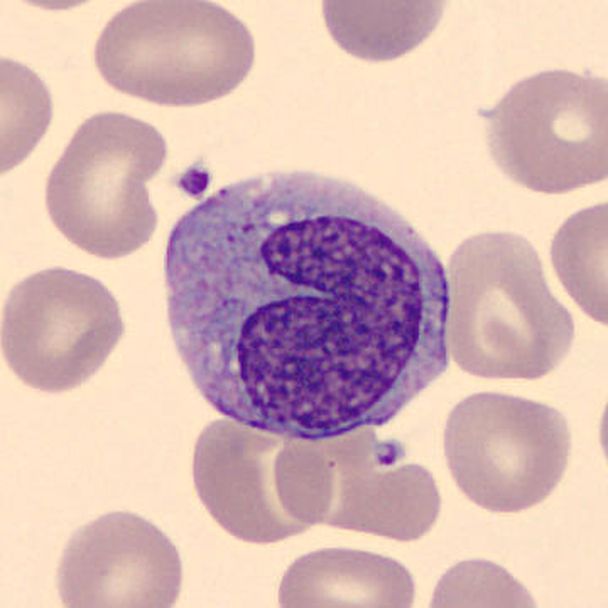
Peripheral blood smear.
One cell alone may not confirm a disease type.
The cell is a monocyte.